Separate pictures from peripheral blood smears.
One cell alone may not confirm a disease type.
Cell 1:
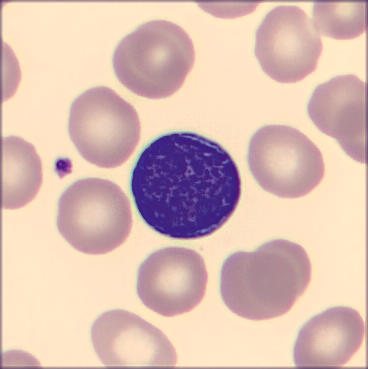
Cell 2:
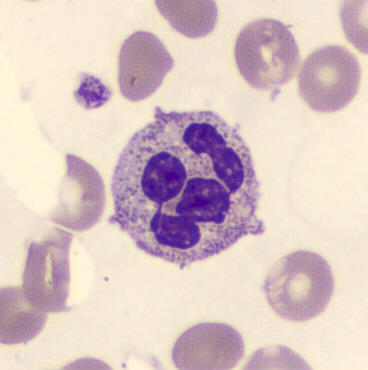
Cell 1: lymphoblast
Cell 2: neutrophil